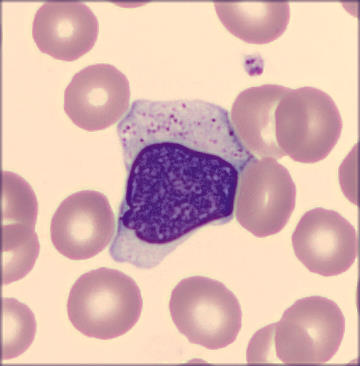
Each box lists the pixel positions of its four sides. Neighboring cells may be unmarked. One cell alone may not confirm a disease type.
Blood smear, cell morphology.
Large granular lymphocyte: left=110, top=95, right=245, bottom=269